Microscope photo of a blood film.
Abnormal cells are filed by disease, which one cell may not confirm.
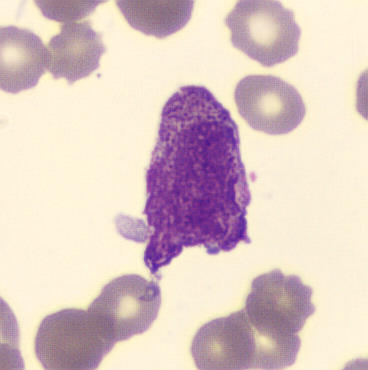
This is an acute promyelocytic leukemia (AML-M3) cell.